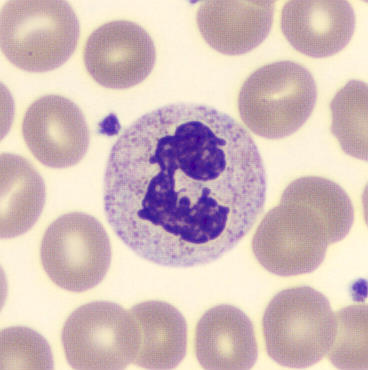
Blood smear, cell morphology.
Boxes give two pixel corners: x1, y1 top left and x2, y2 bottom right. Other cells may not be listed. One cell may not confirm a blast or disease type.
Neutrophil: x1=100 y1=100 x2=268 y2=270